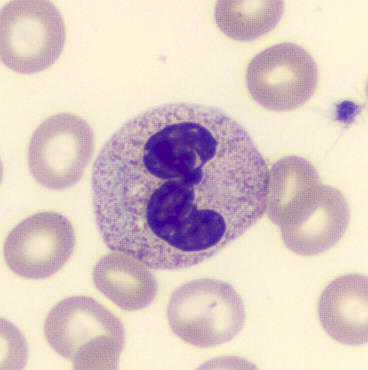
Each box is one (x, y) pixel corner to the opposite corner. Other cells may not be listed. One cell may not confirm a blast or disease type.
Microscope photo of a blood film.
(90, 97) to (269, 275): neutrophil